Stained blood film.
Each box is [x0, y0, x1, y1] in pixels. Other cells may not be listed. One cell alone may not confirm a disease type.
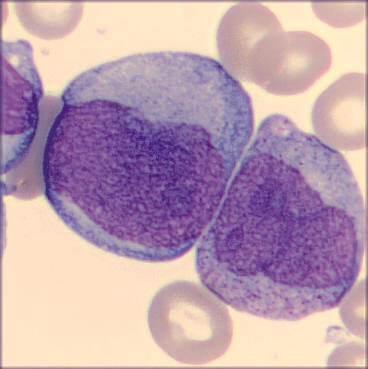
Monoblast: [41, 48, 256, 264]
Monoblast: [194, 115, 363, 324]